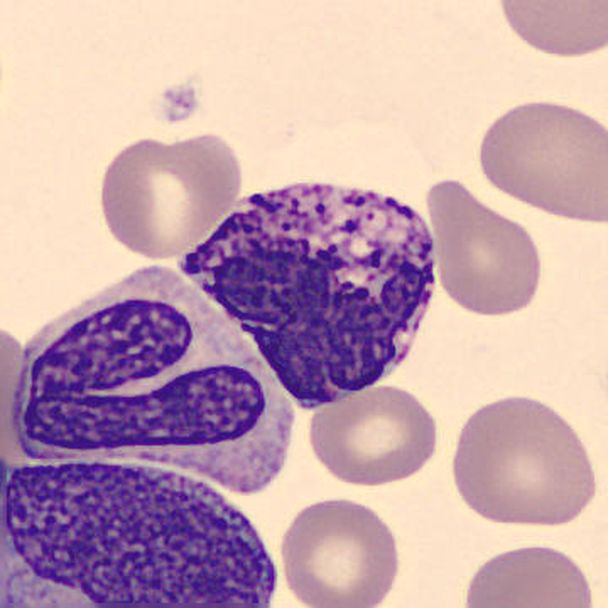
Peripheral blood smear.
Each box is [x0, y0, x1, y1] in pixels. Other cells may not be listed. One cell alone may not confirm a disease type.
[16, 266, 296, 490]: neutrophil
[173, 176, 385, 392]: basophil